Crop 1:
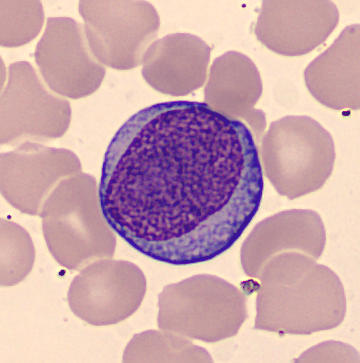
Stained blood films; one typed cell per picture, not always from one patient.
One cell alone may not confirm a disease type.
Monoblast.
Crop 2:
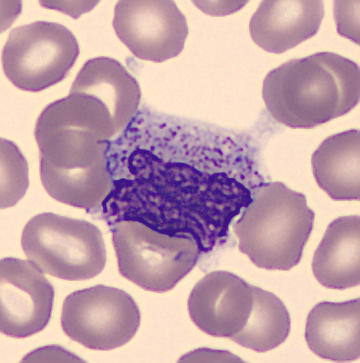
Metamyelocyte.
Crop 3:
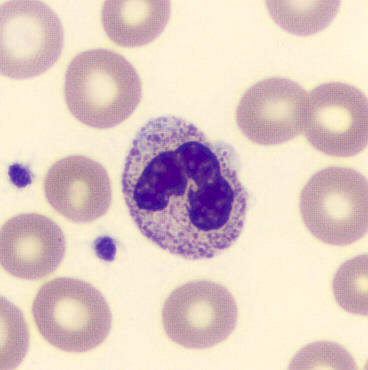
Neutrophil.
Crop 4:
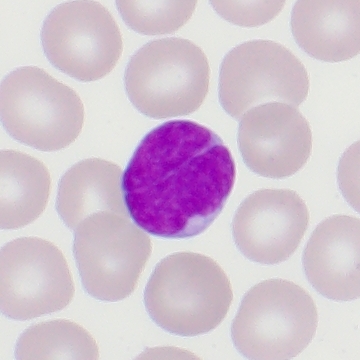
Follicular lymphoma cell.
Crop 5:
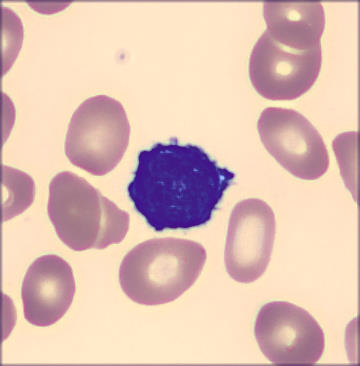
Lymphocyte.
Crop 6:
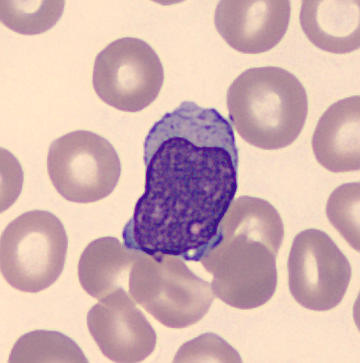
Hyperbasophilic/activated lymphocyte.